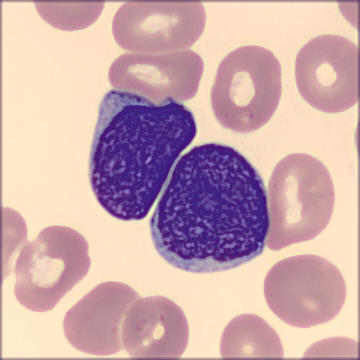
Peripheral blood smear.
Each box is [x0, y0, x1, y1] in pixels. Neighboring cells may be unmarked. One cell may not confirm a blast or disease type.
[87, 87, 197, 220]: undifferentiated blast
[151, 142, 268, 275]: undifferentiated blast